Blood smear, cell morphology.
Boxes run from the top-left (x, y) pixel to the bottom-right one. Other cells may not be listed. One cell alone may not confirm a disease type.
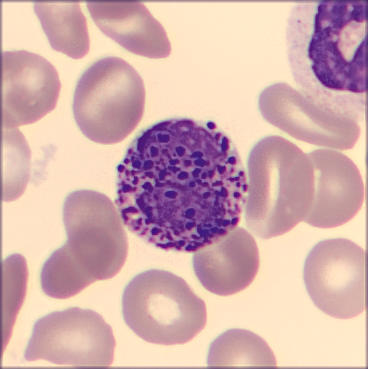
Basophil: (112, 115) to (246, 253)